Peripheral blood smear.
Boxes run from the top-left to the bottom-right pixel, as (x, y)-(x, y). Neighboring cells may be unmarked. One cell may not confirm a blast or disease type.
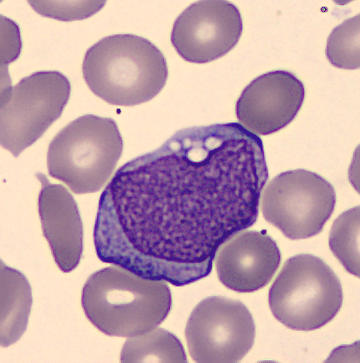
(92, 121)-(267, 288): myeloblast